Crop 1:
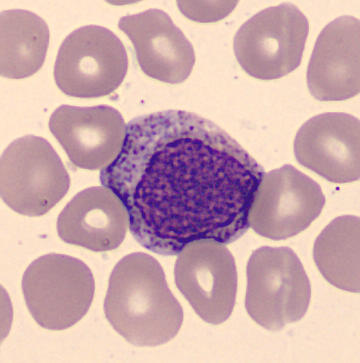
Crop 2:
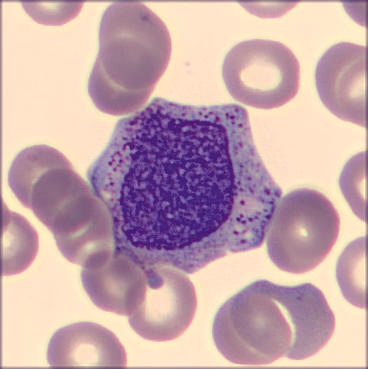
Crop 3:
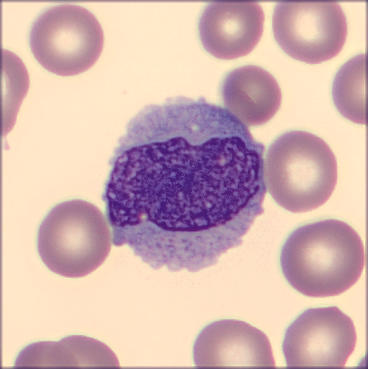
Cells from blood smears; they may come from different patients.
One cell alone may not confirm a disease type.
Crop 1: myelocyte
Crop 2: myelocyte
Crop 3: monocyte